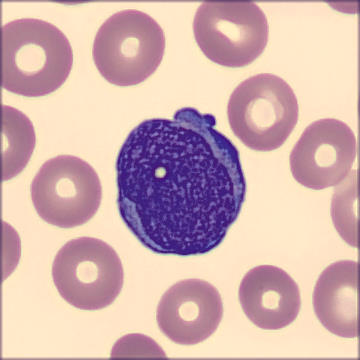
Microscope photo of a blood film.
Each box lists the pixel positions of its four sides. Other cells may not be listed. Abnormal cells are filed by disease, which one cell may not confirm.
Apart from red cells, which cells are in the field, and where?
Acute promyelocytic leukemia (AML-M3) cell: left=112, top=106, right=249, bottom=258